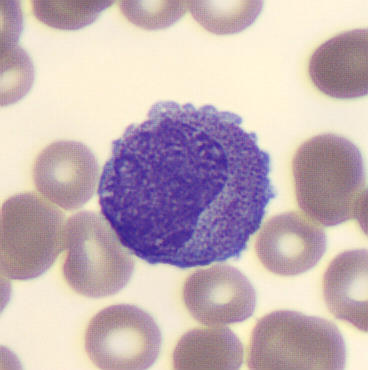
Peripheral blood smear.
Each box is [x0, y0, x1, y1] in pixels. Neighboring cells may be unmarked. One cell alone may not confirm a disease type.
Acute promyelocytic leukemia (AML-M3) cell: [93, 97, 279, 273]